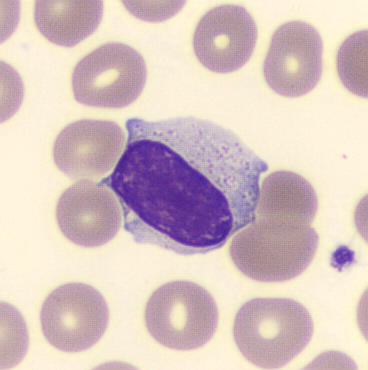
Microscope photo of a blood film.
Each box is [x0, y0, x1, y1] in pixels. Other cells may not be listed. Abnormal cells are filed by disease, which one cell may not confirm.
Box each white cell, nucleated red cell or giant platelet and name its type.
Hyperbasophilic/activated lymphocyte: [107, 114, 265, 259]